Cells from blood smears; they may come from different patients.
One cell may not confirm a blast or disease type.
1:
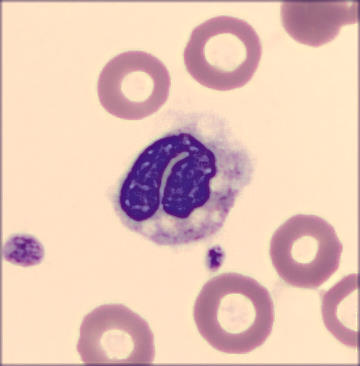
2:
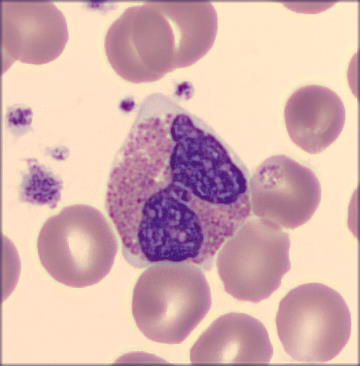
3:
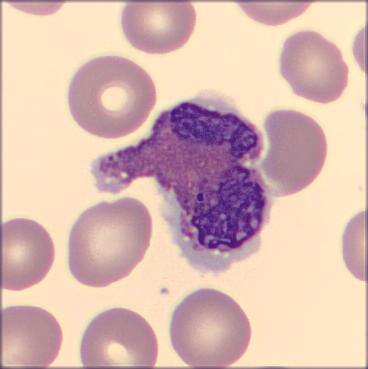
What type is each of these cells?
1: neutrophil
2: eosinophil
3: eosinophil